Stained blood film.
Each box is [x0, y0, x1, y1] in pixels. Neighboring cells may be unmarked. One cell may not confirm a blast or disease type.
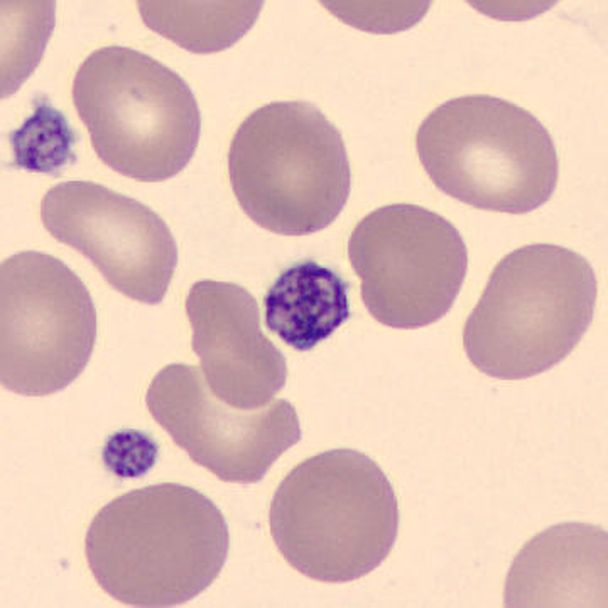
[257, 244, 353, 344]: giant platelet